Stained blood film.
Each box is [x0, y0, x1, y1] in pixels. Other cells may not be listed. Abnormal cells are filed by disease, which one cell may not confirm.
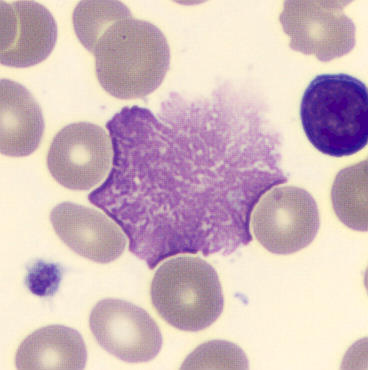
Lysed cell: [86, 85, 289, 272]